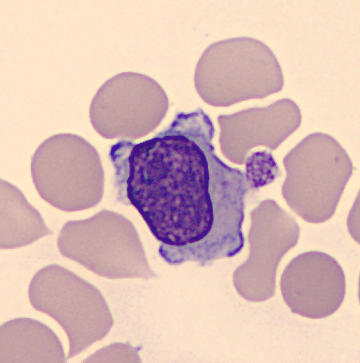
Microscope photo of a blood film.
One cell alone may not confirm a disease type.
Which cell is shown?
Large granular lymphocyte.